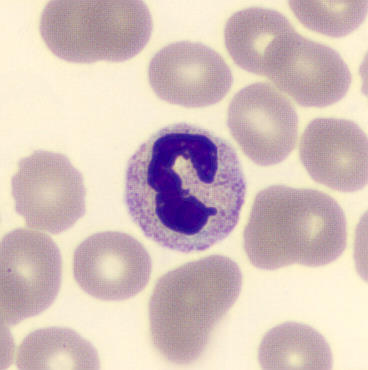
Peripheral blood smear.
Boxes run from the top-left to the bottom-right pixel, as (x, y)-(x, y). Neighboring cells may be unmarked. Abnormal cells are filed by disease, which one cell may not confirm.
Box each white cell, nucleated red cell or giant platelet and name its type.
Neutrophil: (122, 120)-(248, 254)